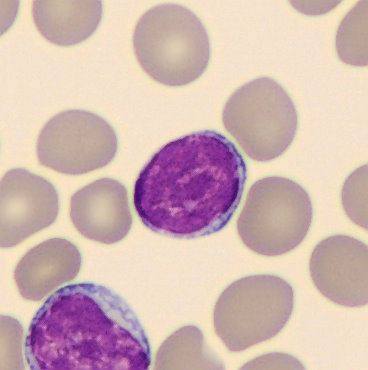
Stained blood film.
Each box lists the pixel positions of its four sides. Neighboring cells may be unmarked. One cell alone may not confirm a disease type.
left=24, top=280, right=154, bottom=370: chronic lymphocytic leukemia cell
left=130, top=125, right=249, bottom=242: chronic lymphocytic leukemia cell